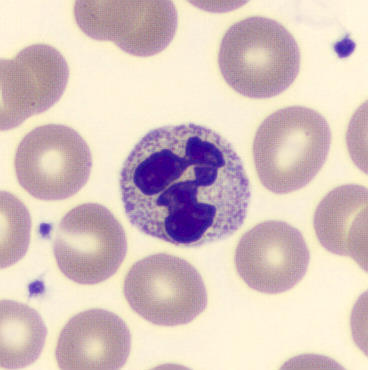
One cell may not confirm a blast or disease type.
Microscope photo of a blood film.
The cell is a neutrophil.